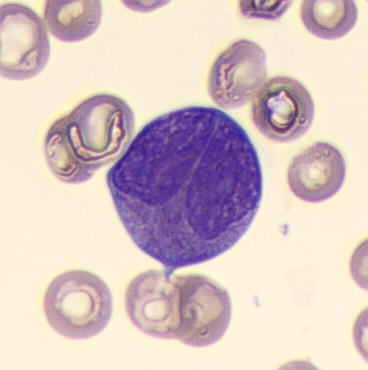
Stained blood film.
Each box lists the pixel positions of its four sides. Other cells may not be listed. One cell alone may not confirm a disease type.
left=102, top=101, right=271, bottom=272: acute promyelocytic leukemia (AML-M3) cell